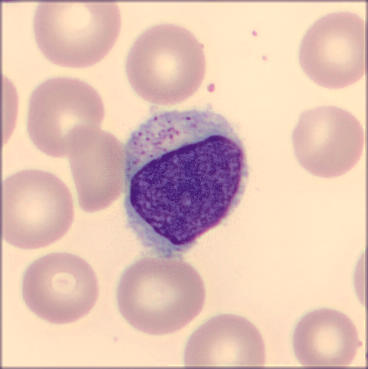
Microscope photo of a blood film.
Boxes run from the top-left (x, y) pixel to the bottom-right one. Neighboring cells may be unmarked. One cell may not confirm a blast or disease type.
(123, 105) to (248, 258): large granular lymphocyte